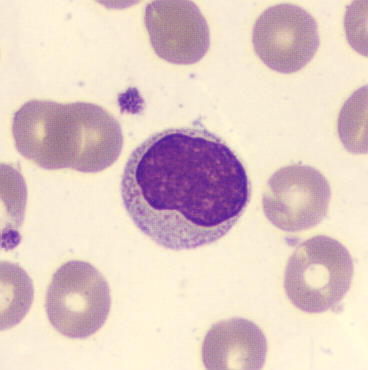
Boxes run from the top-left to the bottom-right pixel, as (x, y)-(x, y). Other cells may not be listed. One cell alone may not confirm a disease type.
Blood smear, cell morphology.
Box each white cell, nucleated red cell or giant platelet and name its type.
Large granular lymphocyte: (119, 124)-(254, 253)